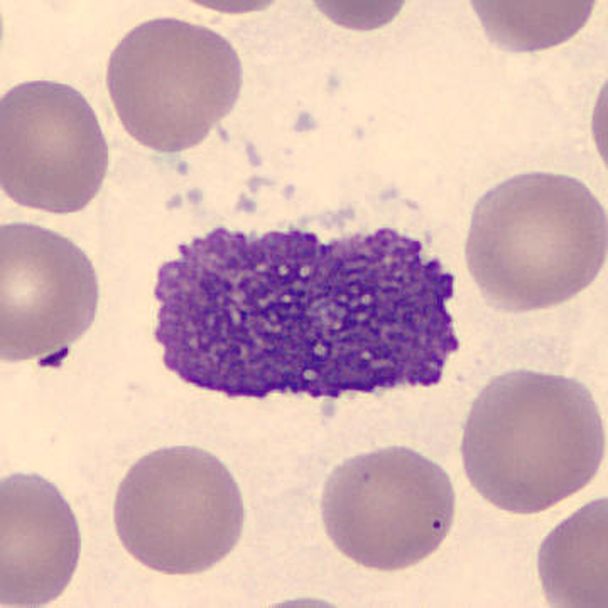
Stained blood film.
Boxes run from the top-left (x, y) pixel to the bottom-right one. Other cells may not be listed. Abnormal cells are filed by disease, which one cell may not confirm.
(149, 216) to (451, 401): lysed cell